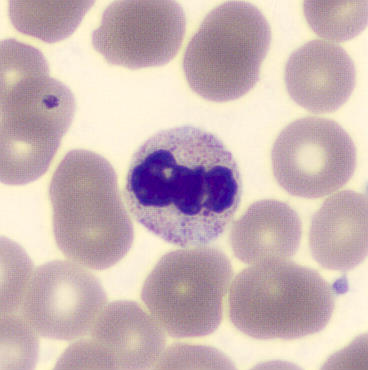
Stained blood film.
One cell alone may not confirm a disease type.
Cell type: neutrophil.